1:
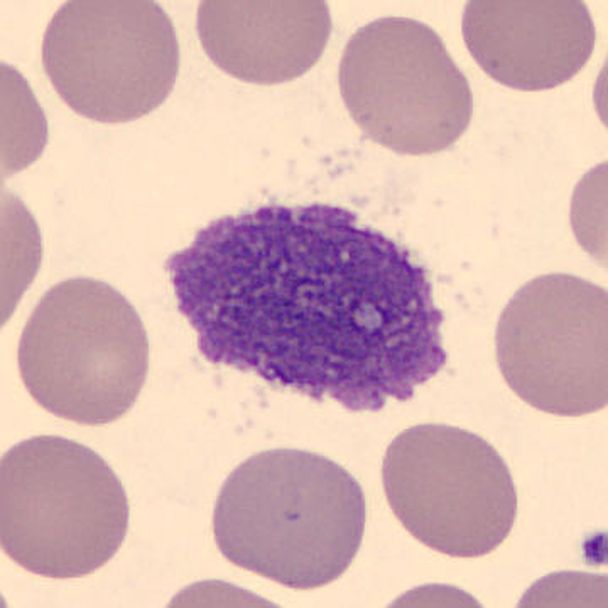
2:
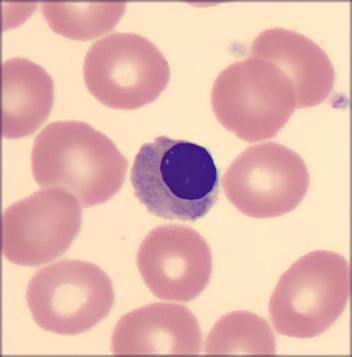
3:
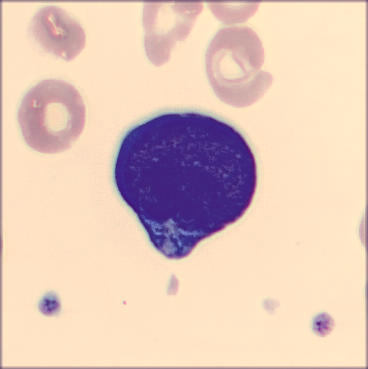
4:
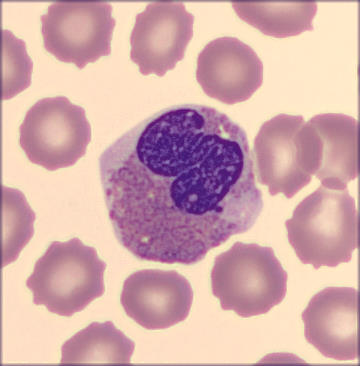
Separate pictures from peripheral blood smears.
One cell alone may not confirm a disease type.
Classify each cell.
1: lysed cell
2: erythroblast
3: lymphoblast
4: eosinophil